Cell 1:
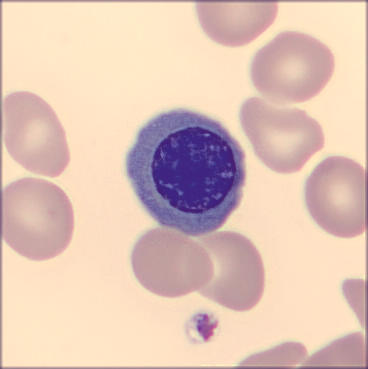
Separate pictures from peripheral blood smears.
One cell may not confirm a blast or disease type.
Erythroblast.
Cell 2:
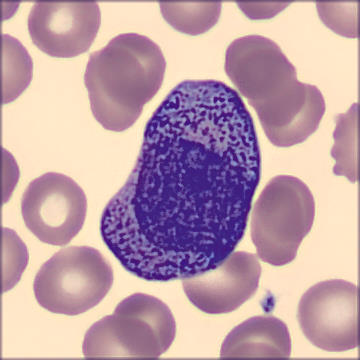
Acute promyelocytic leukemia (AML-M3) cell.
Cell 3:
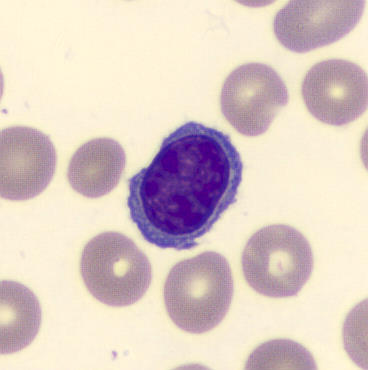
Lymphocyte.
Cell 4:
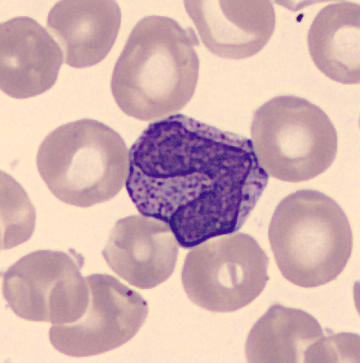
Metamyelocyte.
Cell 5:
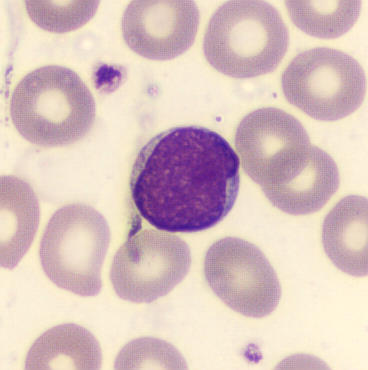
Mantle cell lymphoma cell.
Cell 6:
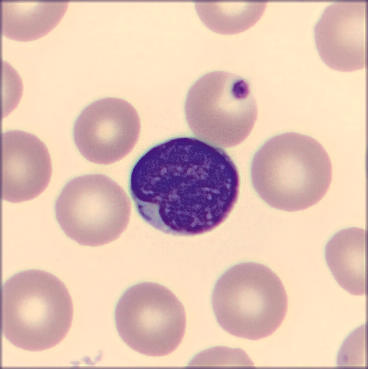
Chronic lymphocytic leukemia cell.
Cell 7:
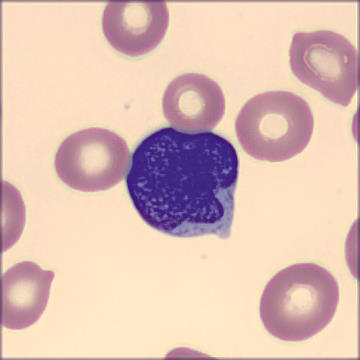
Undifferentiated blast.
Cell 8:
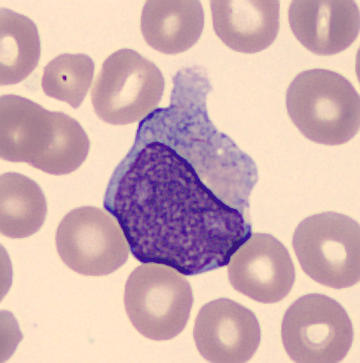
Myeloblast.